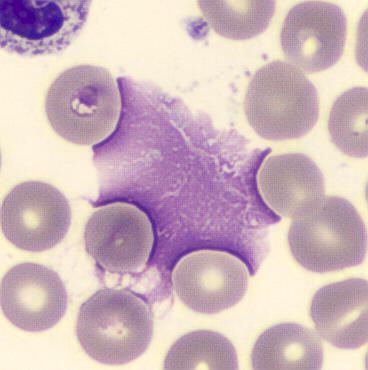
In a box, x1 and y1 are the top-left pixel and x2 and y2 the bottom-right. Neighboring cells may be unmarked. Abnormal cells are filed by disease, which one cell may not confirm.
Blood smear, cell morphology.
Lysed cell: x1=84 y1=63 x2=279 y2=325